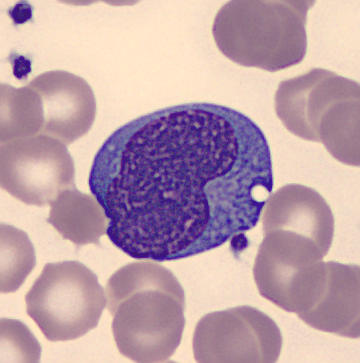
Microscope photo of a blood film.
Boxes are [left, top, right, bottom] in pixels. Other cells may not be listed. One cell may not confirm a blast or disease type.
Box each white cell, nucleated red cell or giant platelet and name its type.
Hyperbasophilic/activated lymphocyte: [86, 98, 274, 262]